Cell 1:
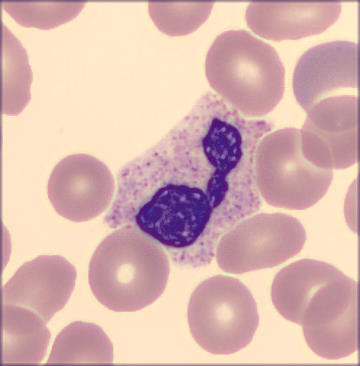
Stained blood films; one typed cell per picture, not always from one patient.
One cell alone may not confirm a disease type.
Neutrophil.
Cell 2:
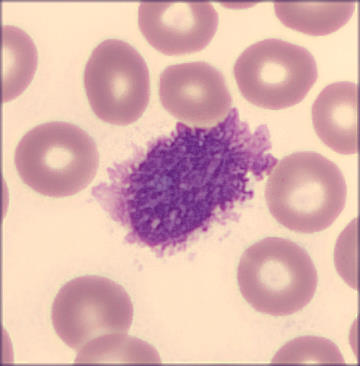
Lysed cell.
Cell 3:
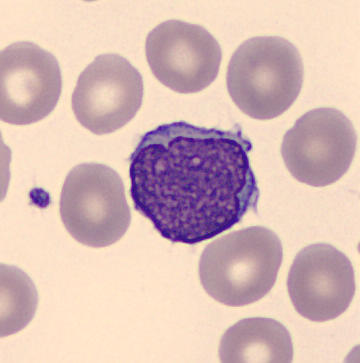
Mantle cell lymphoma cell.